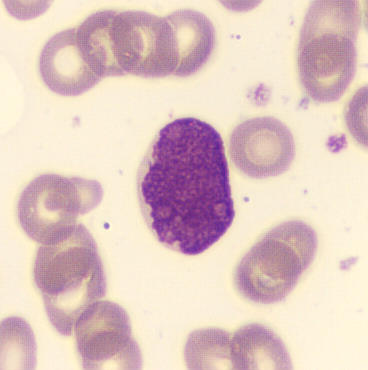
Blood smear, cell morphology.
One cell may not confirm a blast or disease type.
Lymphoblast.